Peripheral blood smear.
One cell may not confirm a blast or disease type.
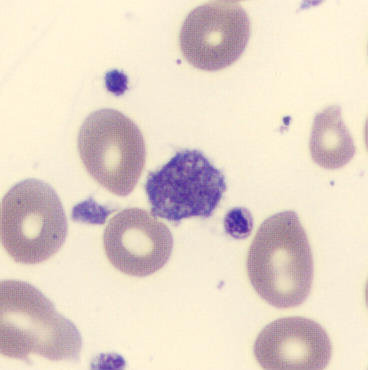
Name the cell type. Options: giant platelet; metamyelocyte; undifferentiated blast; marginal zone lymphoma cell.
This is a giant platelet.